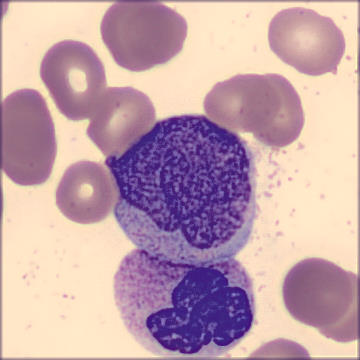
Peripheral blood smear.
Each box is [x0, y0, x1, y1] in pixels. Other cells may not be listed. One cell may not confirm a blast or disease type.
Acute promyelocytic leukemia (AML-M3) cell: [103, 113, 259, 266]